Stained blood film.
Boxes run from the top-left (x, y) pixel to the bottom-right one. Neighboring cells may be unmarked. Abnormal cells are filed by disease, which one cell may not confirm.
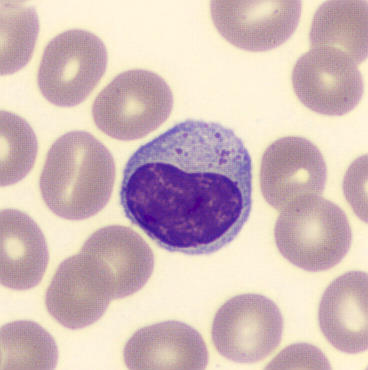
(118, 117) to (257, 259): large granular lymphocyte